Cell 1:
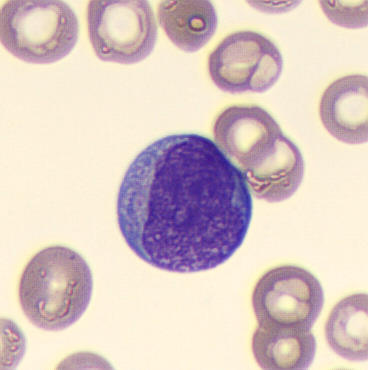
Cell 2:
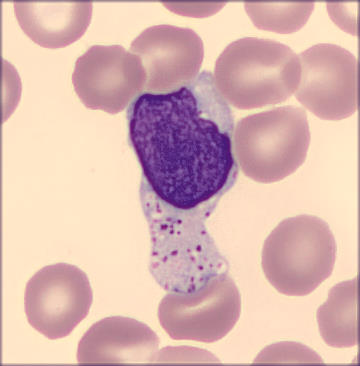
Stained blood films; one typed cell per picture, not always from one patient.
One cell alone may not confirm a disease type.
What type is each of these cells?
Cell 1: acute promyelocytic leukemia (AML-M3) cell
Cell 2: large granular lymphocyte